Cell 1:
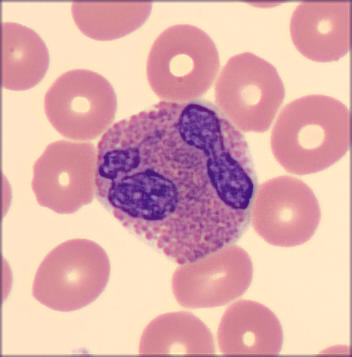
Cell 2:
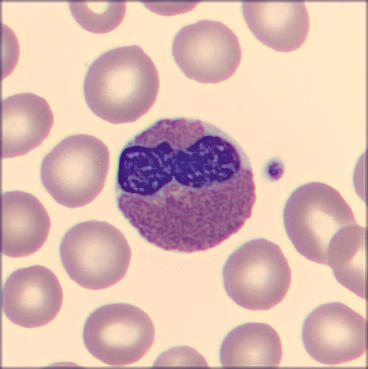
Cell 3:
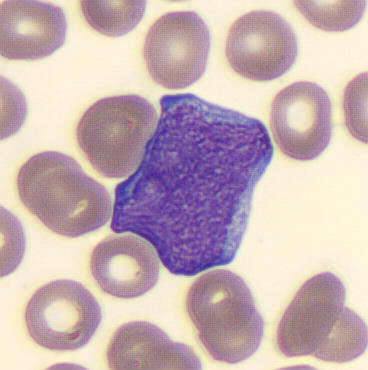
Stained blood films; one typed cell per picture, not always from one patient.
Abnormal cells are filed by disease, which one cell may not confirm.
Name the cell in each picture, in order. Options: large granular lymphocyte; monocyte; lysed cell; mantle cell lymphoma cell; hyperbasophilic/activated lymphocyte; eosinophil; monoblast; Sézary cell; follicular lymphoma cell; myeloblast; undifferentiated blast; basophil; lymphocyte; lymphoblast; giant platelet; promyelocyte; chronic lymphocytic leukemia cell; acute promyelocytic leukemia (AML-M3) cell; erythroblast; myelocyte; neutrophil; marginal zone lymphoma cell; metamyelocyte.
Cell 1: eosinophil
Cell 2: eosinophil
Cell 3: myeloblast